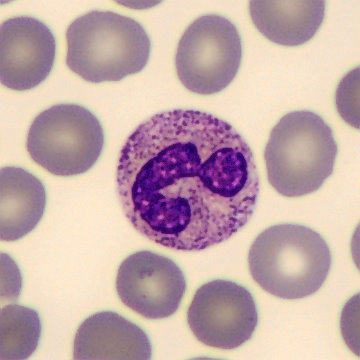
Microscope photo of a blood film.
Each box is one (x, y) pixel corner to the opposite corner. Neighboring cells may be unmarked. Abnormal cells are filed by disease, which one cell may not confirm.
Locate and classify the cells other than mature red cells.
Neutrophil: (112, 106) to (263, 254)